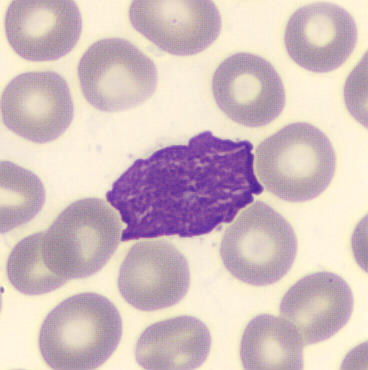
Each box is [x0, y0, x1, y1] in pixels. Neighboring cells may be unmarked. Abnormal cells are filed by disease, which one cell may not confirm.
Peripheral blood smear.
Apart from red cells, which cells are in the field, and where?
Lysed cell: [105, 127, 261, 241]